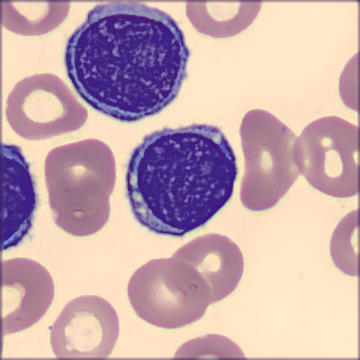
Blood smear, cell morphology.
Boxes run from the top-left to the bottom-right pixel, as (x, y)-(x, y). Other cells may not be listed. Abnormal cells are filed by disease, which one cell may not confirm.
(65, 0)-(191, 125): lymphocyte
(130, 117)-(243, 231): lymphocyte